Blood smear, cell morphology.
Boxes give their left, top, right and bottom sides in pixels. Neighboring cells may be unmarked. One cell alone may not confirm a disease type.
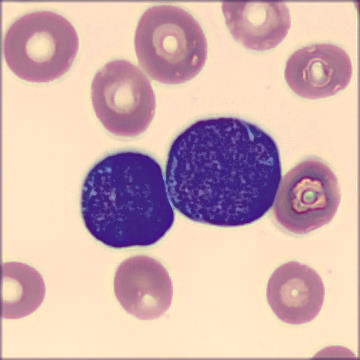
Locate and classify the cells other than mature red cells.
Lymphoblast: left=76, top=147, right=175, bottom=250
Lymphoblast: left=164, top=112, right=283, bottom=229